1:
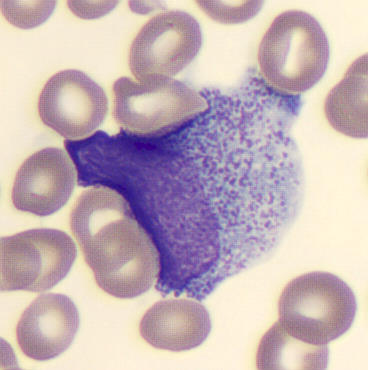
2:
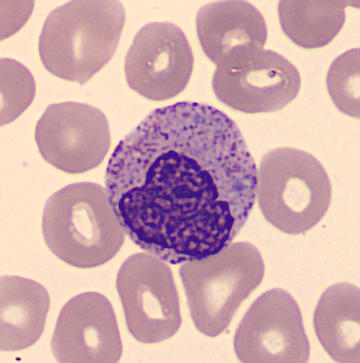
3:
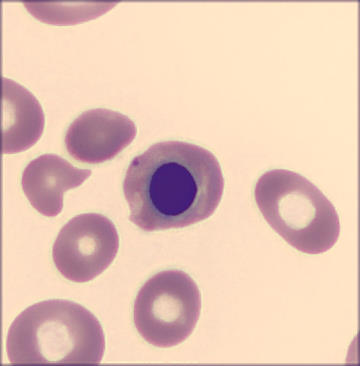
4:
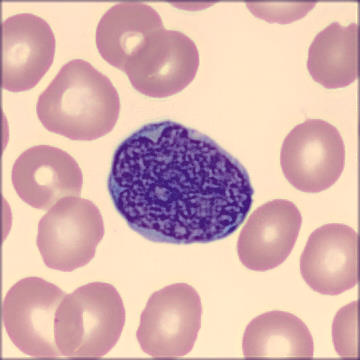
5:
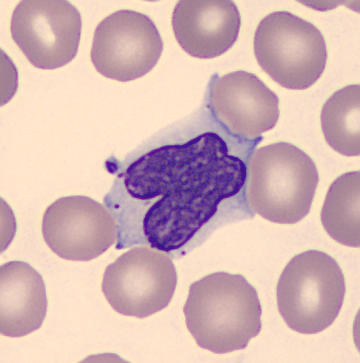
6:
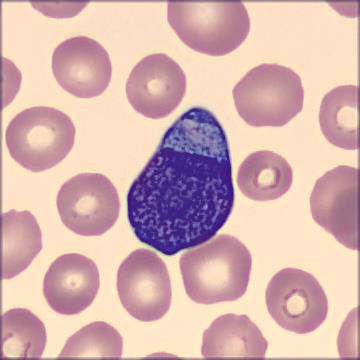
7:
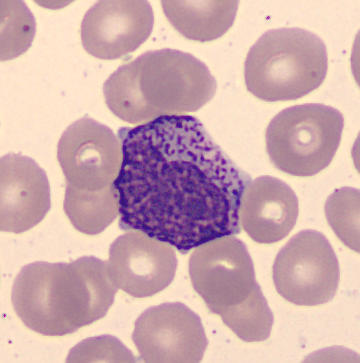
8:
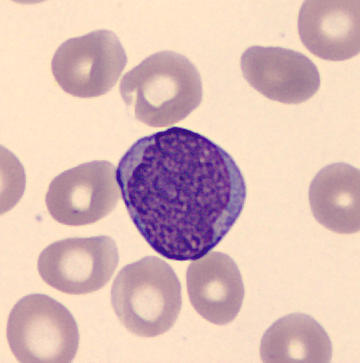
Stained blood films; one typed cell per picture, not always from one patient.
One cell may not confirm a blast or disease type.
1: promyelocyte
2: metamyelocyte
3: erythroblast
4: undifferentiated blast
5: large granular lymphocyte
6: lymphoblast
7: myelocyte
8: lymphoblast